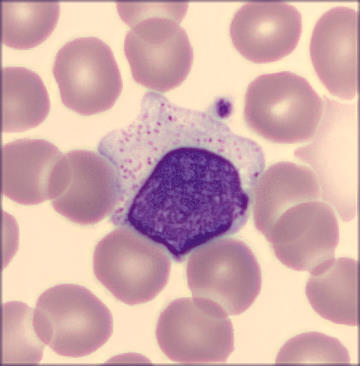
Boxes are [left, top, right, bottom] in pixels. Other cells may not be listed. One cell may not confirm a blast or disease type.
Microscope photo of a blood film.
Large granular lymphocyte: [95, 91, 262, 262]